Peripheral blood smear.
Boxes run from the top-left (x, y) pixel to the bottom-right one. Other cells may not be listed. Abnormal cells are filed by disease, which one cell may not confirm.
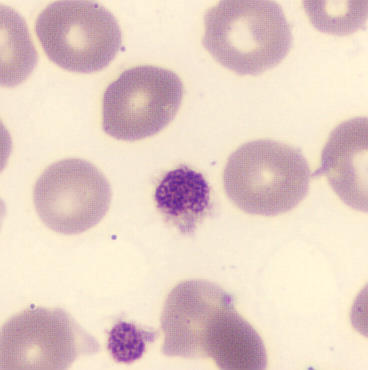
(151, 162) to (215, 236): giant platelet